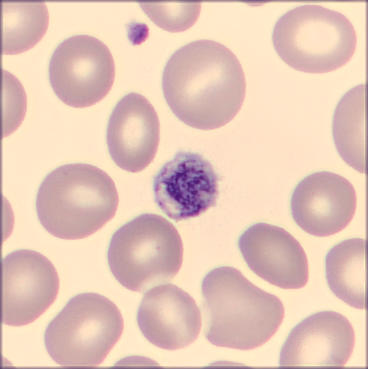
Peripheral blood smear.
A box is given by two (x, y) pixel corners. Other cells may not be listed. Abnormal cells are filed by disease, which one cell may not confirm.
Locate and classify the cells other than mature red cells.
Giant platelet: (128, 143)-(227, 228)